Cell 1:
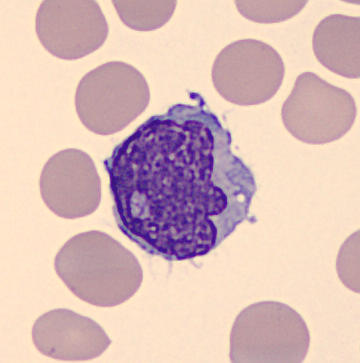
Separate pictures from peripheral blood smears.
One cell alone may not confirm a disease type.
Mantle cell lymphoma cell.
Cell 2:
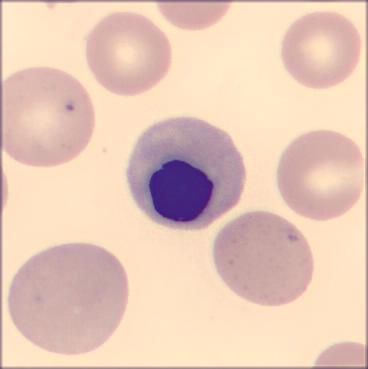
Erythroblast.